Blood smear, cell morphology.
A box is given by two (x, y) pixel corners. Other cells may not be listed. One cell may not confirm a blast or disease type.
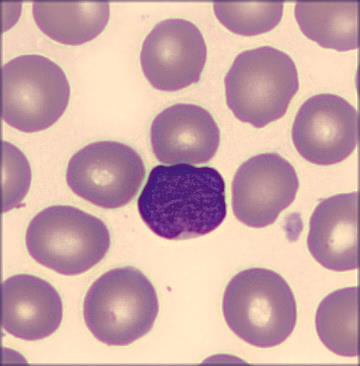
(136, 161)-(226, 240): follicular lymphoma cell